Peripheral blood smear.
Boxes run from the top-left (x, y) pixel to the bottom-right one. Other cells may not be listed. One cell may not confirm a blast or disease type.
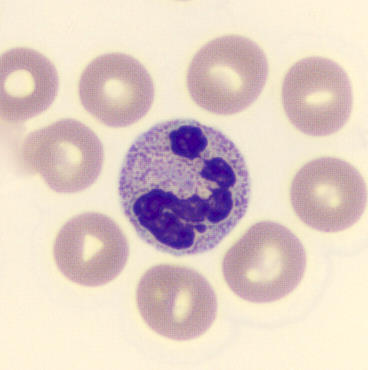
Neutrophil: (115, 116) to (255, 259)